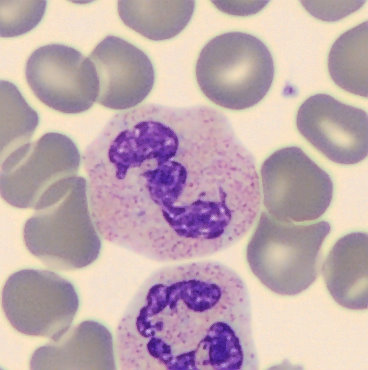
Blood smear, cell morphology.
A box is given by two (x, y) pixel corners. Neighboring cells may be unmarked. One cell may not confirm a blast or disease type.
(83, 100)-(262, 263): neutrophil
(114, 260)-(261, 370): neutrophil